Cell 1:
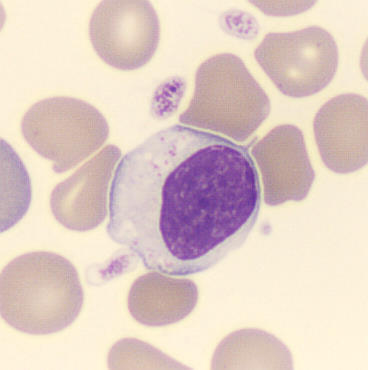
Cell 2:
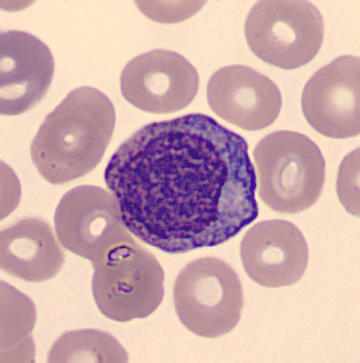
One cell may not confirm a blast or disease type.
Cells from blood smears; they may come from different patients.
Cell 1: large granular lymphocyte
Cell 2: promyelocyte